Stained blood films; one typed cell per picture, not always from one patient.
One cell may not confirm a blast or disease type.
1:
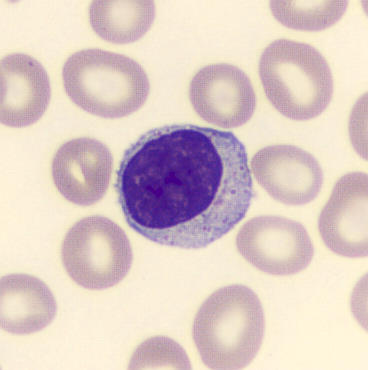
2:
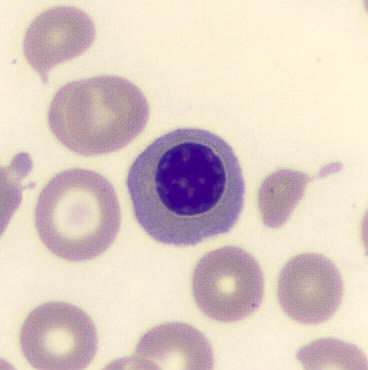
1: large granular lymphocyte
2: erythroblast